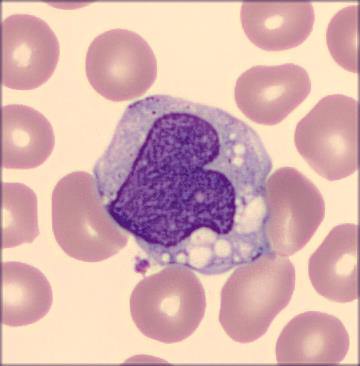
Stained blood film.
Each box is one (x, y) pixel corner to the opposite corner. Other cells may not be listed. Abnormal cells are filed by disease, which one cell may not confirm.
Monocyte: (92, 91) to (273, 277)